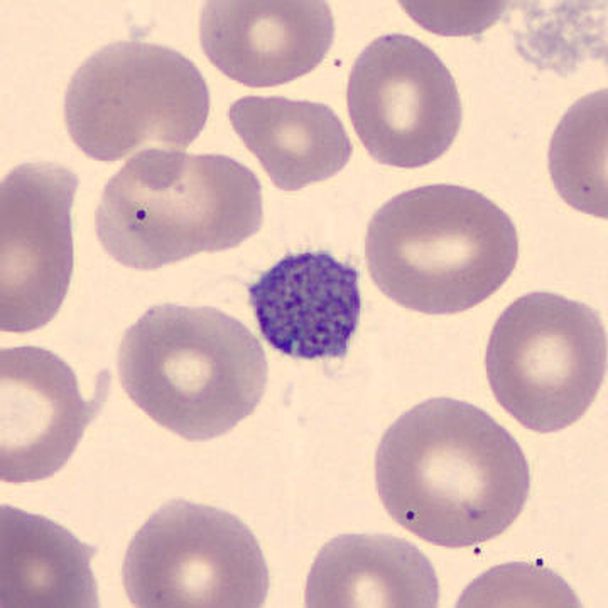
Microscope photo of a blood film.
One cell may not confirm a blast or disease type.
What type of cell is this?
Giant platelet.